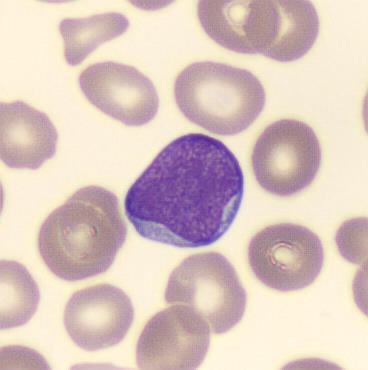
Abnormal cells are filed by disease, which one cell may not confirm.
Stained blood film.
Classified as an undifferentiated blast.